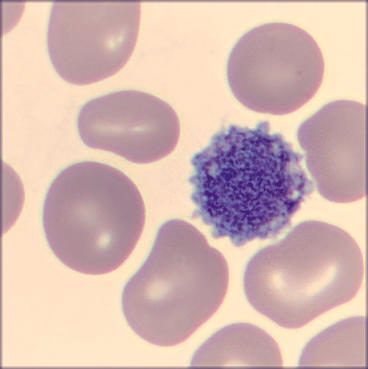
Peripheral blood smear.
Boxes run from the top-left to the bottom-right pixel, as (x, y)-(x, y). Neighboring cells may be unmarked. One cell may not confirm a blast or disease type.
Giant platelet: (186, 120)-(307, 246)